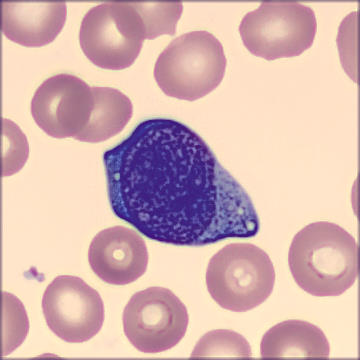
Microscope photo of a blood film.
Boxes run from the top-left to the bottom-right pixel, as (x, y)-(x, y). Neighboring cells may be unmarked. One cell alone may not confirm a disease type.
Lymphoblast: (100, 116)-(259, 250)